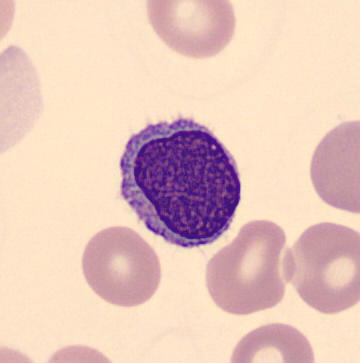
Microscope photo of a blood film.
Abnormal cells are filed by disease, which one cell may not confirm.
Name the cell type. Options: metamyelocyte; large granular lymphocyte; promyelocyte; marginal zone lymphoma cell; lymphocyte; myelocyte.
The cell is a marginal zone lymphoma cell.